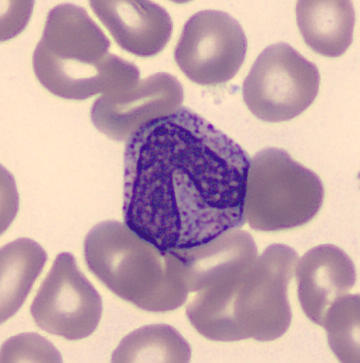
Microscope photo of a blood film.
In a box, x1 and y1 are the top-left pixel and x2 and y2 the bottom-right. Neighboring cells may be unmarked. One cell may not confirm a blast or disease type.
Metamyelocyte: x1=121 y1=107 x2=250 y2=258